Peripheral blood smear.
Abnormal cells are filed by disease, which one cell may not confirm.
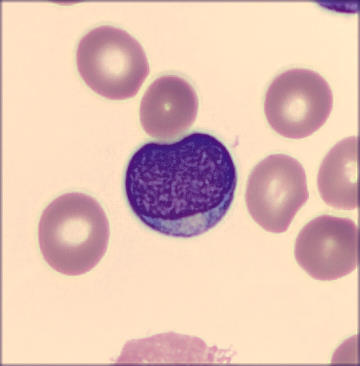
Lymphoblast.